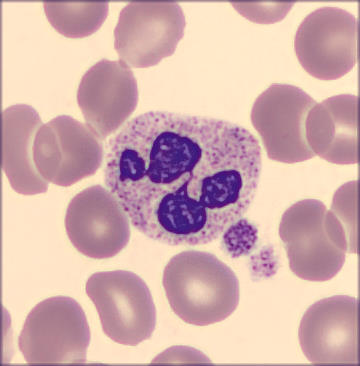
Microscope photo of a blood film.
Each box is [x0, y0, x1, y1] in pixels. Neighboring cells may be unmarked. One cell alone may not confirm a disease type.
Neutrophil: [103, 106, 261, 248]